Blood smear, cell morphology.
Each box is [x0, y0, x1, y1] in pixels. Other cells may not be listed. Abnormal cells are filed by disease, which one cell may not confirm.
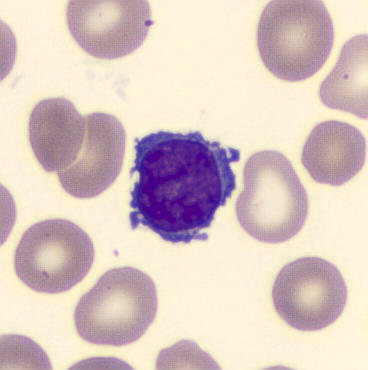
Lymphocyte: [127, 126, 238, 245]